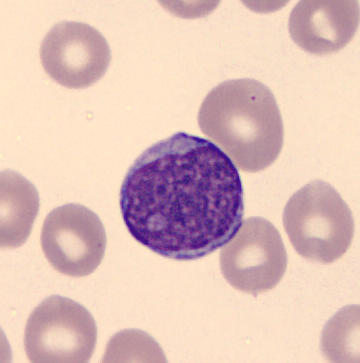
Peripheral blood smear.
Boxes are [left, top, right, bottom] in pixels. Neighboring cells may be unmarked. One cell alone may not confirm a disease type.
Lymphoblast: [117, 130, 245, 262]